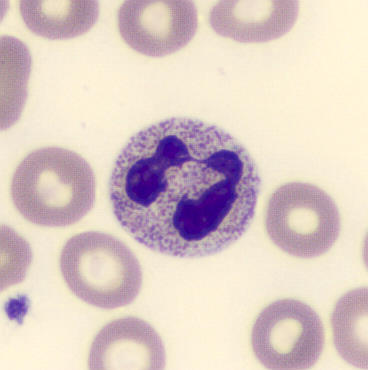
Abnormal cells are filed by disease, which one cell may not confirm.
Blood smear, cell morphology.
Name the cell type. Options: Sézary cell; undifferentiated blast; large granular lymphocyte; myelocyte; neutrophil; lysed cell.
This is a neutrophil.